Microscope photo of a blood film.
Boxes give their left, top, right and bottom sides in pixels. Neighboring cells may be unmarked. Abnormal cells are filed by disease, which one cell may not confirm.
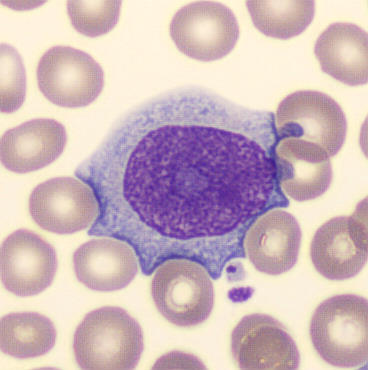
Monoblast: left=73, top=84, right=291, bottom=280